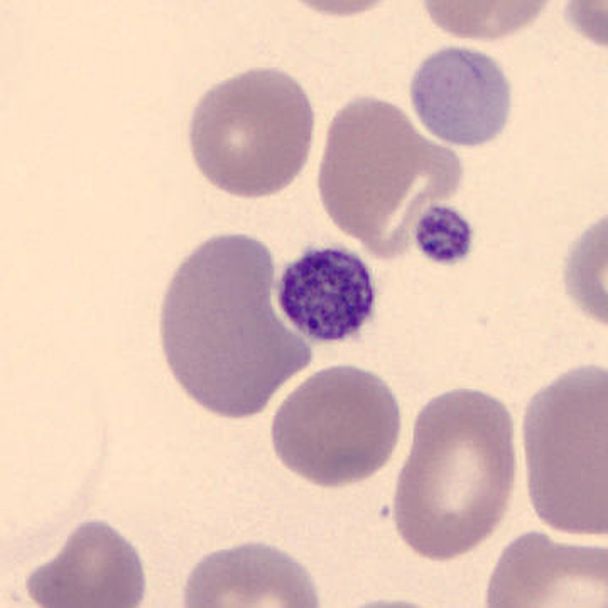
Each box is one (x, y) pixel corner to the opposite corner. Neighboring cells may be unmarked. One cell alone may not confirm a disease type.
Peripheral blood smear.
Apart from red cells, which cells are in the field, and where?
Giant platelet: (277, 245) to (376, 340)